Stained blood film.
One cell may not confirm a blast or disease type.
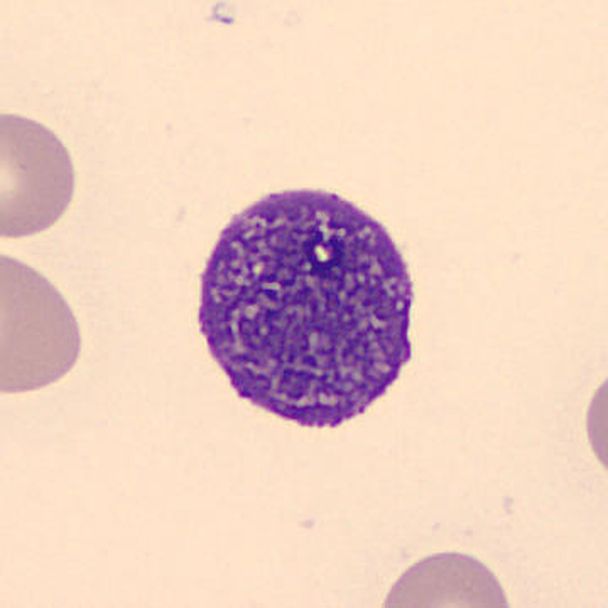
Lysed cell.